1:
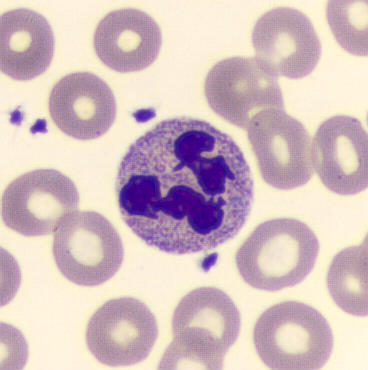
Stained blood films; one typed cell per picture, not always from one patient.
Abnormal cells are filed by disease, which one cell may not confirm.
Neutrophil.
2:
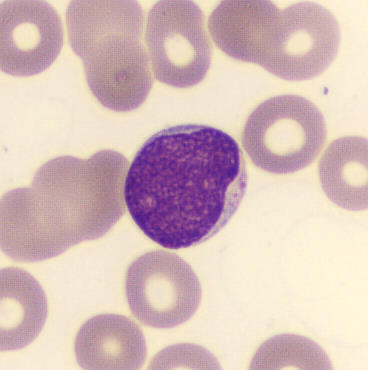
Myeloblast.
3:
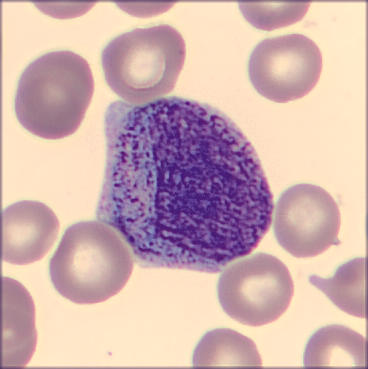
Promyelocyte.
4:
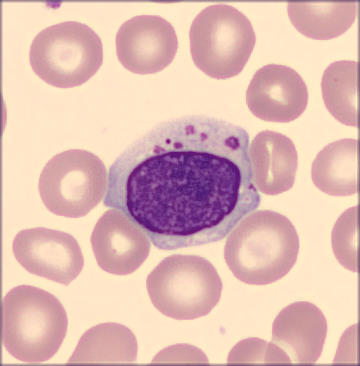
Large granular lymphocyte.